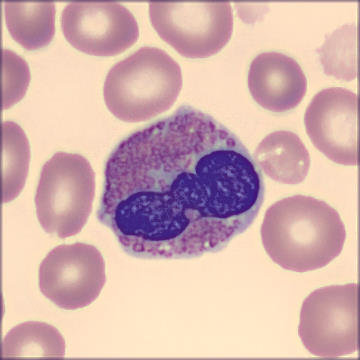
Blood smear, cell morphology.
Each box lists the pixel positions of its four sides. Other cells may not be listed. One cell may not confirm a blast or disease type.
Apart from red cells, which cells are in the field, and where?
Eosinophil: left=95, top=104, right=266, bottom=261